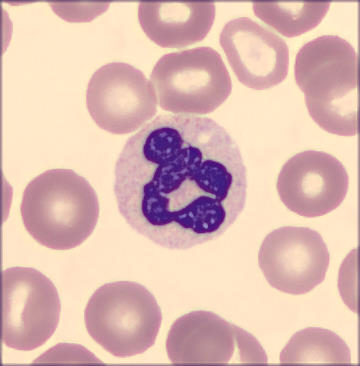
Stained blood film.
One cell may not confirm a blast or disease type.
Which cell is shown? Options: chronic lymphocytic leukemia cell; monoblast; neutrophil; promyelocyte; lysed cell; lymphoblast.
This is a neutrophil.